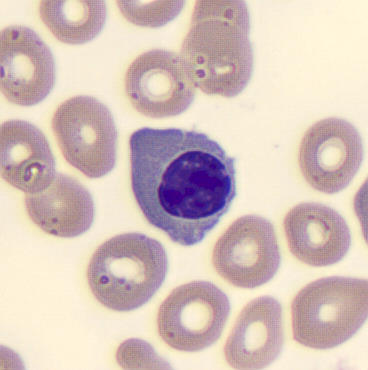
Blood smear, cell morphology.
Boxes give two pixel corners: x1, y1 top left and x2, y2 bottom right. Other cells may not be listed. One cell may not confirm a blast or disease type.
x1=128 y1=123 x2=239 y2=247: erythroblast